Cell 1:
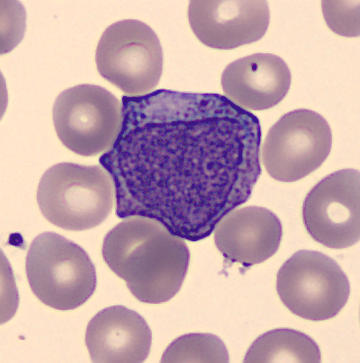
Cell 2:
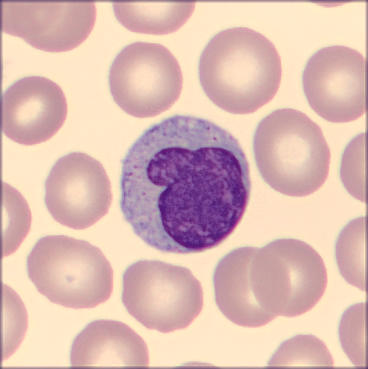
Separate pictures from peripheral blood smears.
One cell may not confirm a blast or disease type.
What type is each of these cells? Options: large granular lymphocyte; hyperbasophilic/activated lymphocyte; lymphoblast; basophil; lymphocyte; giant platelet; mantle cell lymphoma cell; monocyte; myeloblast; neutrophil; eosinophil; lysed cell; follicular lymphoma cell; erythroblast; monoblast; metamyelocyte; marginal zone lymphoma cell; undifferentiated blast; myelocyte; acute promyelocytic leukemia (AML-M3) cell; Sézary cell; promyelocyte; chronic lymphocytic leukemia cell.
Cell 1: promyelocyte
Cell 2: lymphocyte